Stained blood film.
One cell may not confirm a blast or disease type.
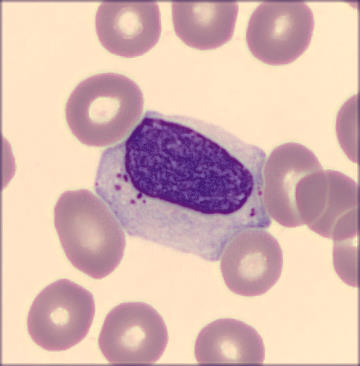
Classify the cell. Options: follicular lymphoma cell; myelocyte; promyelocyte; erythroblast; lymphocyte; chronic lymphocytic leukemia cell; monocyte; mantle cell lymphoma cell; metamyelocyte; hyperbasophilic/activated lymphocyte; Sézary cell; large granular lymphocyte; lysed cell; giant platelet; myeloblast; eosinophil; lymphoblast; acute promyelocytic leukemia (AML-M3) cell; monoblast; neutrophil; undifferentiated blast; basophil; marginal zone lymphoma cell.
The cell is a large granular lymphocyte.